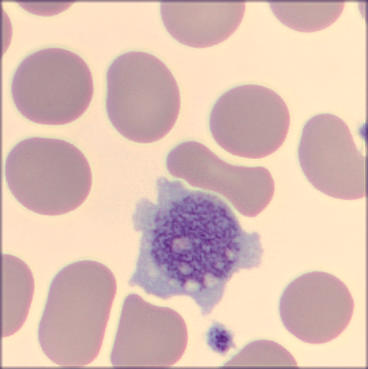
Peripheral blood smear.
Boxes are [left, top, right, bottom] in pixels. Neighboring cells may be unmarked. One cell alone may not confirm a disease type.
Giant platelet: [129, 179, 259, 314]